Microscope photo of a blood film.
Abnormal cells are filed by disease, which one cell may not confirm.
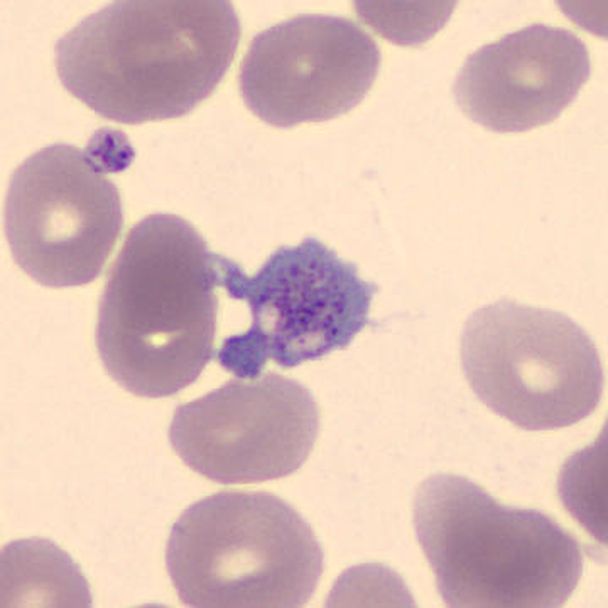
Giant platelet.